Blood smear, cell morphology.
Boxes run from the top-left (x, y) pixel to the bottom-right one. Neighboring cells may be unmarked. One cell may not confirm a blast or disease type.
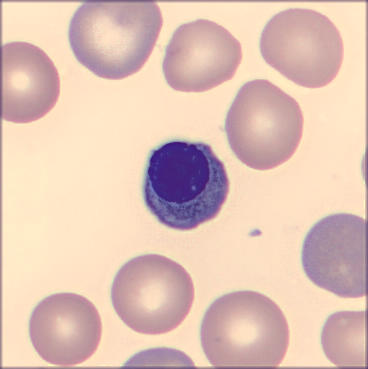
Erythroblast: (141, 136) to (228, 230)